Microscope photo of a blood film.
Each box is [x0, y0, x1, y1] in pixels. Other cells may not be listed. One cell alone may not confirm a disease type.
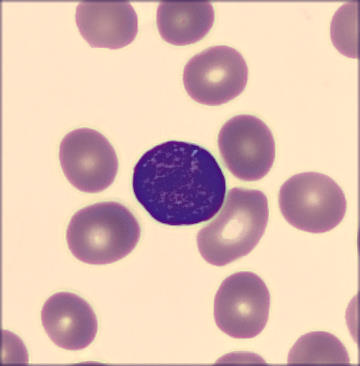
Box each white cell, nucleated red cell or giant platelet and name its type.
Follicular lymphoma cell: [131, 137, 226, 227]